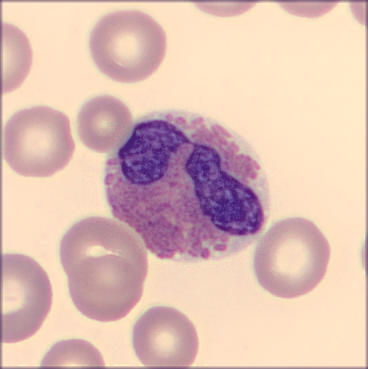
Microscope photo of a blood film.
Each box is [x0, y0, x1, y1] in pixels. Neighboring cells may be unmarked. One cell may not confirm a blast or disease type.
Eosinophil: [103, 106, 269, 261]